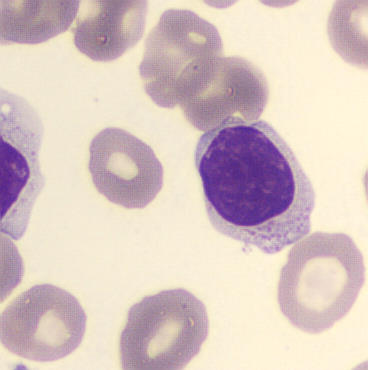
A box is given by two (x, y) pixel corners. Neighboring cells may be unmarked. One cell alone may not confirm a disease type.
Peripheral blood smear.
(193, 113)-(316, 249): large granular lymphocyte